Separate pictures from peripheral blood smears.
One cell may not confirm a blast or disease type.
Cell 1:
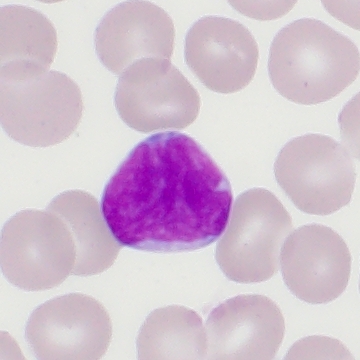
Follicular lymphoma cell.
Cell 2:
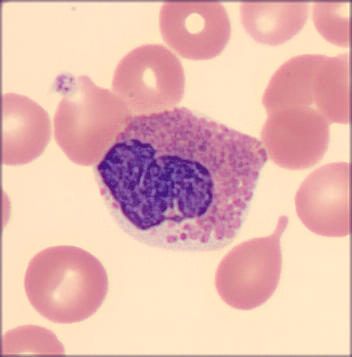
Eosinophil.
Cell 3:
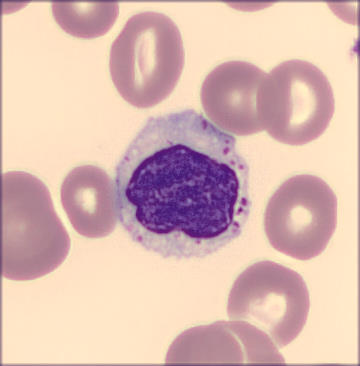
Large granular lymphocyte.